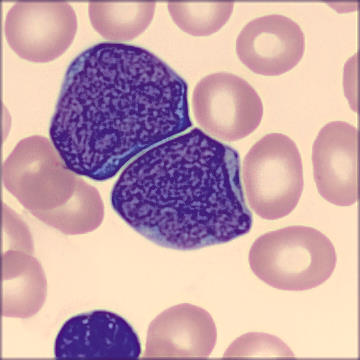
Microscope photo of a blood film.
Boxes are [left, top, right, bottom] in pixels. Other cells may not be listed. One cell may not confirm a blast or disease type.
[49, 42, 189, 181]: undifferentiated blast
[111, 127, 254, 252]: undifferentiated blast